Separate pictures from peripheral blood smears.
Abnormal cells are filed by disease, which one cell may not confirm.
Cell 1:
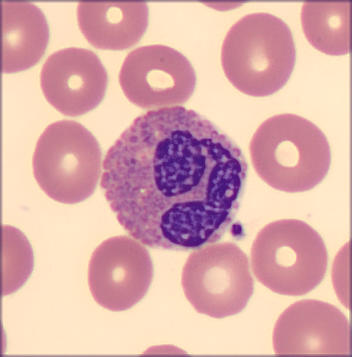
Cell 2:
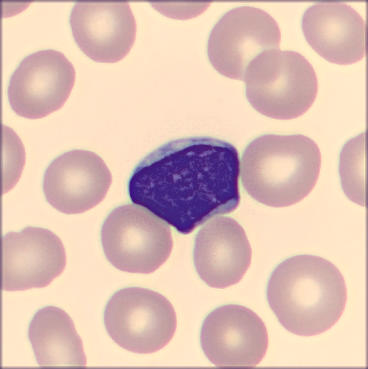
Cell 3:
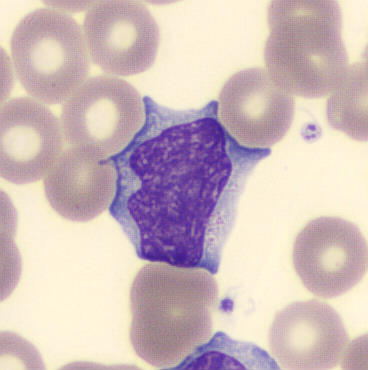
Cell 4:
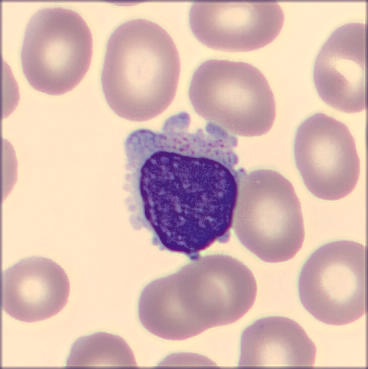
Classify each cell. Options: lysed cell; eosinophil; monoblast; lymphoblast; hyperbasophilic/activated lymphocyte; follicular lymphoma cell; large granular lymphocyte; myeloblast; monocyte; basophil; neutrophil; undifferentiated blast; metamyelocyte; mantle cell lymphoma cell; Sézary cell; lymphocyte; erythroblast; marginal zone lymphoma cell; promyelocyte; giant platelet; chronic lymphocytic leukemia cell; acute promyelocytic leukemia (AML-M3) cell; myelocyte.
Cell 1: eosinophil
Cell 2: chronic lymphocytic leukemia cell
Cell 3: hyperbasophilic/activated lymphocyte
Cell 4: large granular lymphocyte